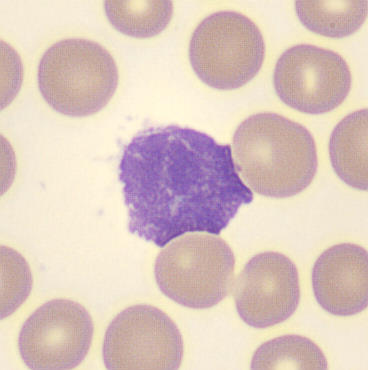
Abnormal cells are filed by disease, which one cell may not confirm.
Blood smear, cell morphology.
Lysed cell.